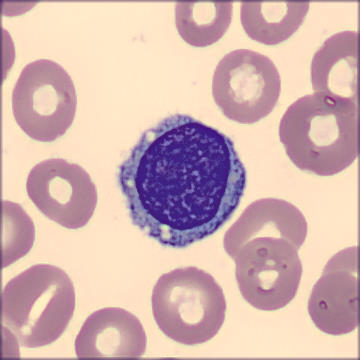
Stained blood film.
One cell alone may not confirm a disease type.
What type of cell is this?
The cell is a mantle cell lymphoma cell.